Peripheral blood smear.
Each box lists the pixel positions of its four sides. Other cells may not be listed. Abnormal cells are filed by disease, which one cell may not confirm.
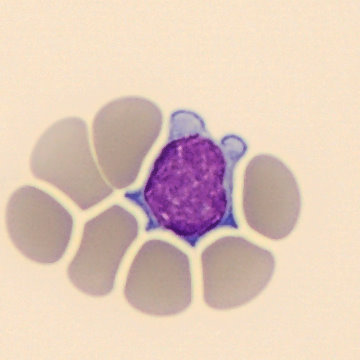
Lymphocyte: left=132, top=107, right=240, bottom=248